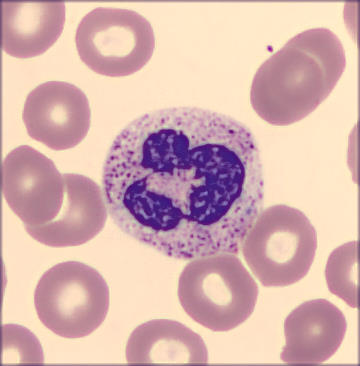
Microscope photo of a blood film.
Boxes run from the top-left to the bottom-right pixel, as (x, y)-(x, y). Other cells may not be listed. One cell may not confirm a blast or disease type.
(101, 103)-(264, 260): neutrophil